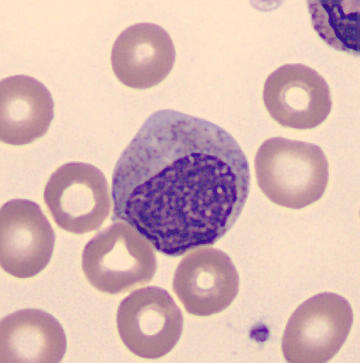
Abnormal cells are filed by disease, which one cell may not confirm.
Microscope photo of a blood film.
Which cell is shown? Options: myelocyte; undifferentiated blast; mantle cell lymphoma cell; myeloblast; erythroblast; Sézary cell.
This is a myelocyte.